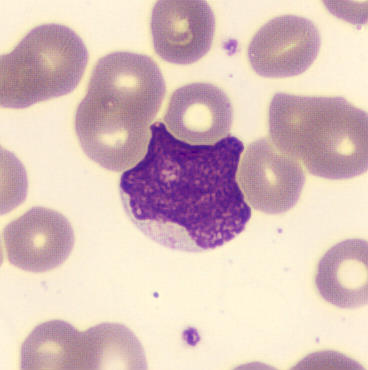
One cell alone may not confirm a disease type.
Blood smear, cell morphology.
Cell type: myeloblast.